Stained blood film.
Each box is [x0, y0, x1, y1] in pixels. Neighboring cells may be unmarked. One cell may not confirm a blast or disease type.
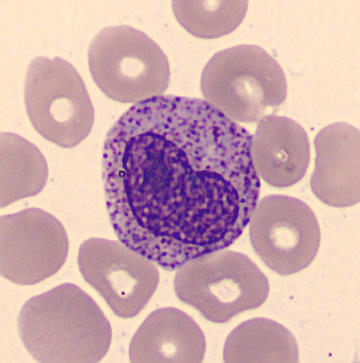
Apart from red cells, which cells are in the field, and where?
Metamyelocyte: [97, 92, 259, 272]